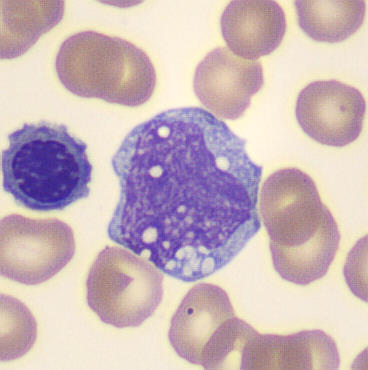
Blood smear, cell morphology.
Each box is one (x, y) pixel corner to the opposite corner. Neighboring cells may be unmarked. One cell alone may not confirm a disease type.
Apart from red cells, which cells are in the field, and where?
Erythroblast: (1, 117) to (95, 216)
Monocyte: (103, 104) to (269, 284)